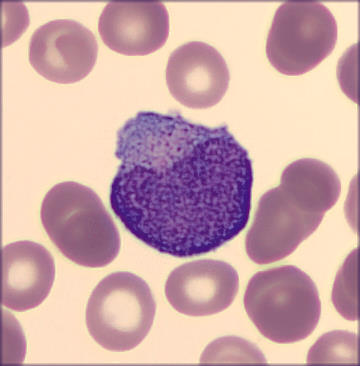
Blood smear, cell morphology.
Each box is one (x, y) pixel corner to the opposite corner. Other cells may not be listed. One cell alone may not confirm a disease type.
(107, 109) to (255, 259): myeloblast